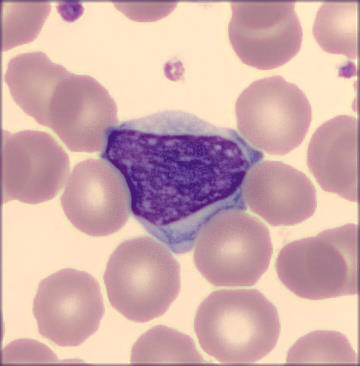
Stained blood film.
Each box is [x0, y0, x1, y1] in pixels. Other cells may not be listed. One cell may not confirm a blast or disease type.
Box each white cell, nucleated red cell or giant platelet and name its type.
Hyperbasophilic/activated lymphocyte: [100, 105, 260, 253]